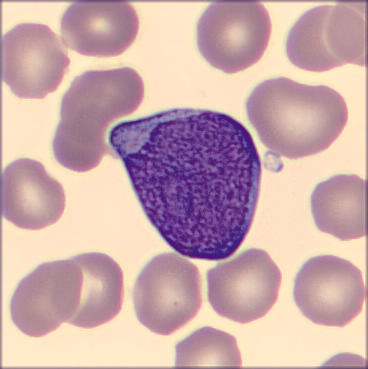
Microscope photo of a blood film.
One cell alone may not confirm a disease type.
Classified as a myeloblast.